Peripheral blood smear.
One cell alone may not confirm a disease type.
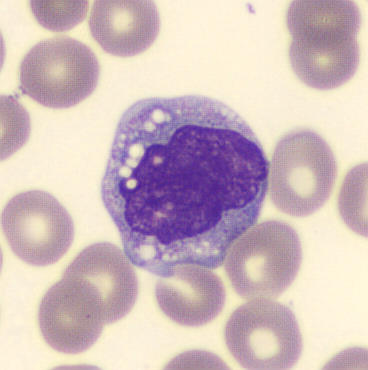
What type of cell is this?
The cell is a monocyte.